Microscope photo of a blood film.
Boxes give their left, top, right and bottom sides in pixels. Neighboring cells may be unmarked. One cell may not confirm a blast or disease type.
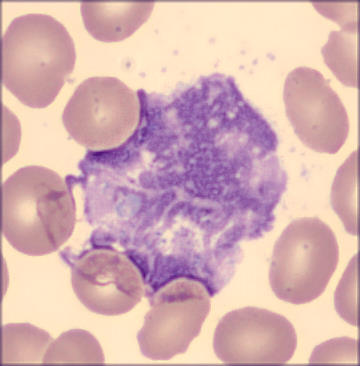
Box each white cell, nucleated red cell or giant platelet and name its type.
Lysed cell: left=78, top=72, right=285, bottom=307